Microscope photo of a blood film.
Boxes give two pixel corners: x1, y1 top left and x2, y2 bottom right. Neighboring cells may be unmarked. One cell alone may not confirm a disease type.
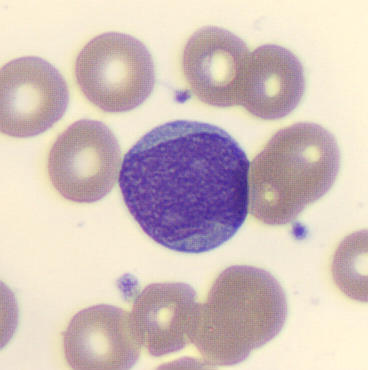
Myeloblast: x1=114 y1=117 x2=254 y2=258